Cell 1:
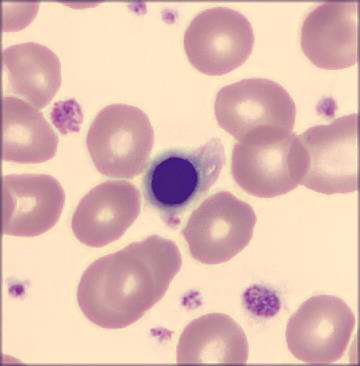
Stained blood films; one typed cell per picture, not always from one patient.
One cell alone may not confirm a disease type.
Erythroblast.
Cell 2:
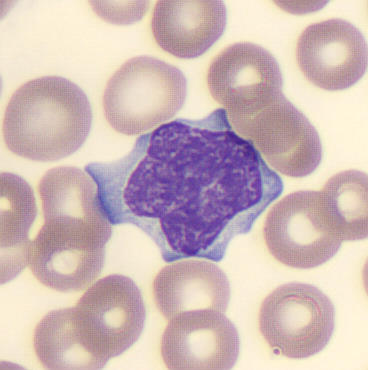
Hyperbasophilic/activated lymphocyte.
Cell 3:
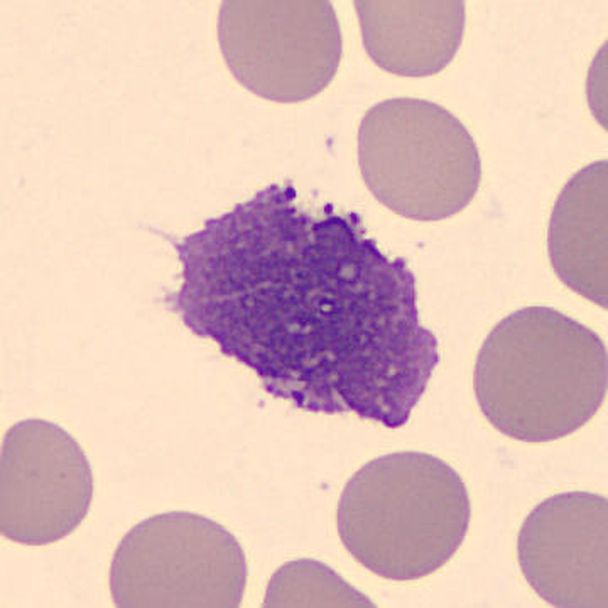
Lysed cell.
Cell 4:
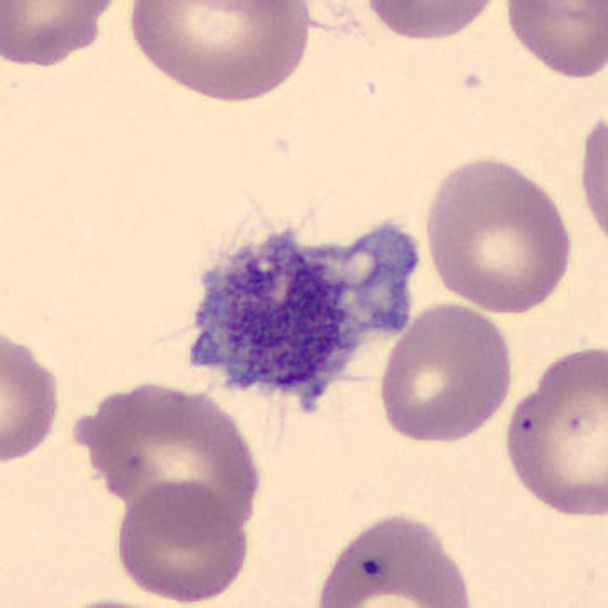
Giant platelet.
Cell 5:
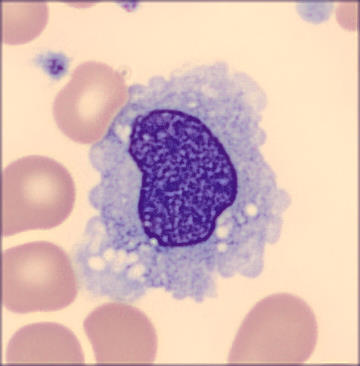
Monocyte.
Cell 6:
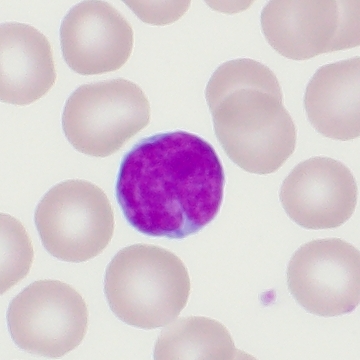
Follicular lymphoma cell.